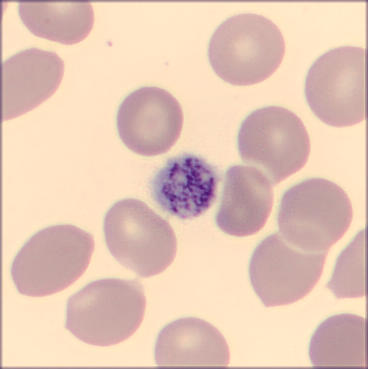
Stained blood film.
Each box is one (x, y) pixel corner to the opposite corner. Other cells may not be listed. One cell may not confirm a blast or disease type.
Giant platelet: (149, 154) to (219, 220)